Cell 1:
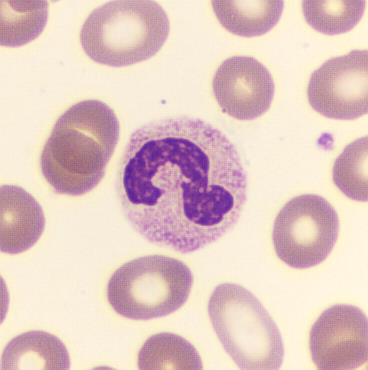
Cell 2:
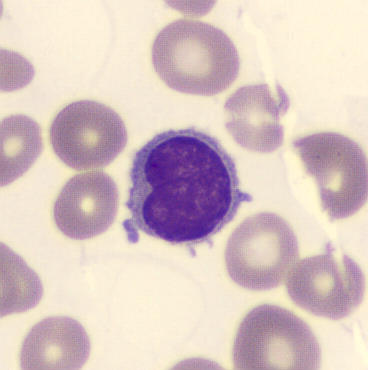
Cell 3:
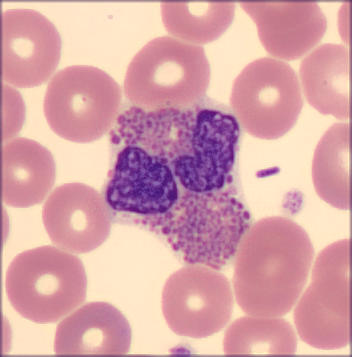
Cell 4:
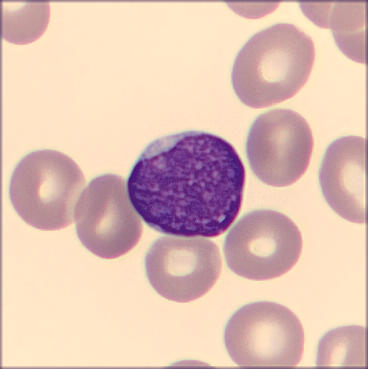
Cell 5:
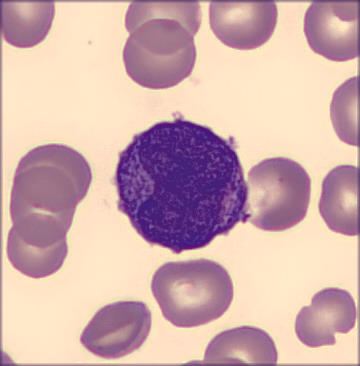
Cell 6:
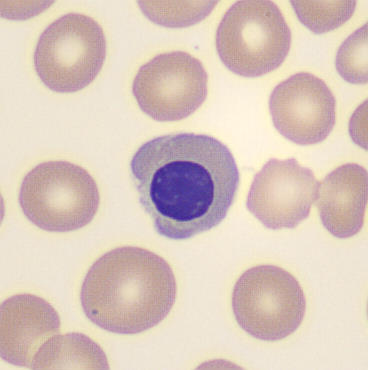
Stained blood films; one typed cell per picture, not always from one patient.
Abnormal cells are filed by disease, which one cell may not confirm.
Cell 1: neutrophil
Cell 2: lymphocyte
Cell 3: eosinophil
Cell 4: lymphoblast
Cell 5: acute promyelocytic leukemia (AML-M3) cell
Cell 6: erythroblast